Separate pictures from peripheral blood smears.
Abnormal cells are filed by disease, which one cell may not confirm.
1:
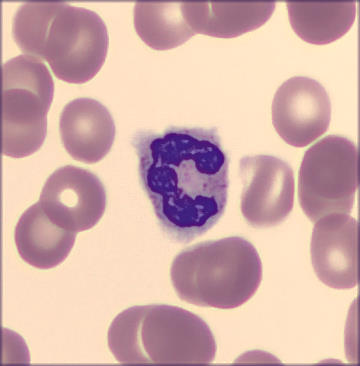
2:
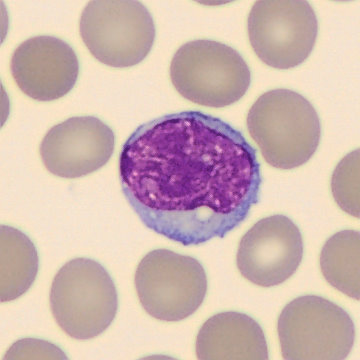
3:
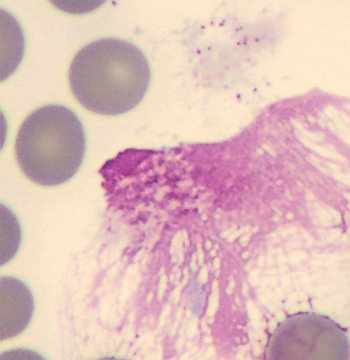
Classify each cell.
1: neutrophil
2: chronic lymphocytic leukemia cell
3: lysed cell